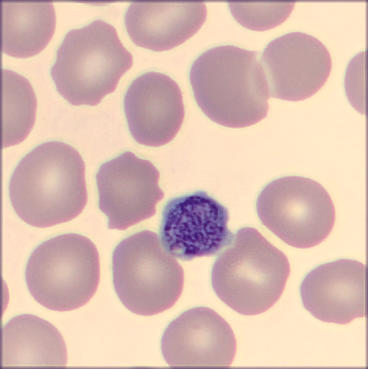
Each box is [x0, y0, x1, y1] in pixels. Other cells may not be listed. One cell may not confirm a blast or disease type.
Microscope photo of a blood film.
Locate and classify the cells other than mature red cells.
Giant platelet: [158, 191, 232, 258]